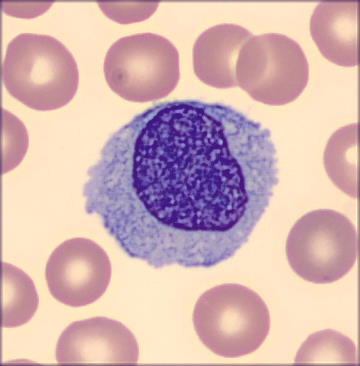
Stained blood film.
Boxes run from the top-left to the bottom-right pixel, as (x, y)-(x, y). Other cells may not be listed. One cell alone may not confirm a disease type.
Marginal zone lymphoma cell: (81, 96)-(281, 272)